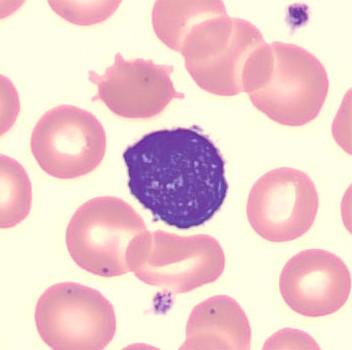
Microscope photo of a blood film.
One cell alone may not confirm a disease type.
Sézary cell.